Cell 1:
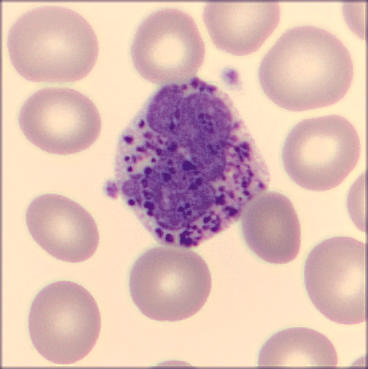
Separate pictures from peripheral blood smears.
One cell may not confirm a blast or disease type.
Basophil.
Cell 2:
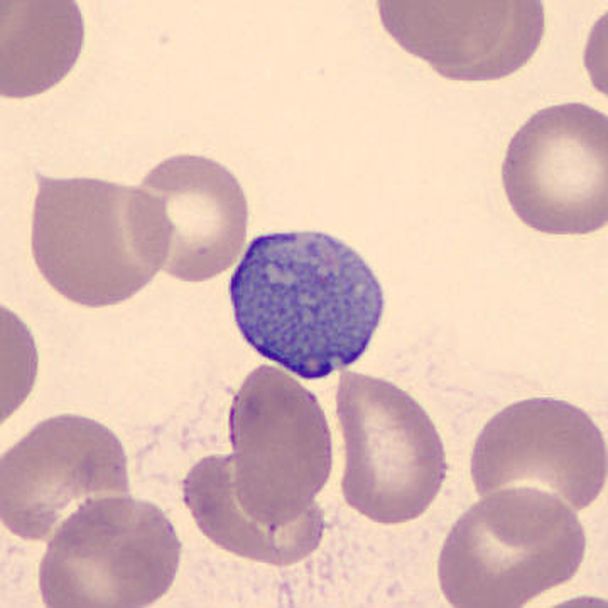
Giant platelet.
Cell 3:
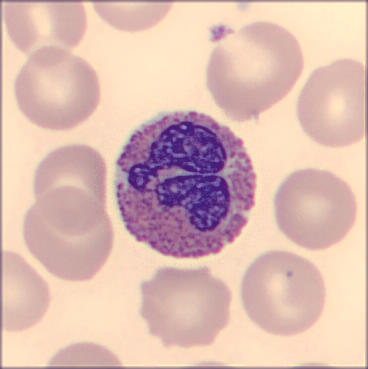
Eosinophil.
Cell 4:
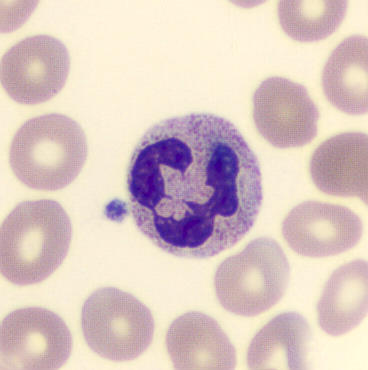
Neutrophil.
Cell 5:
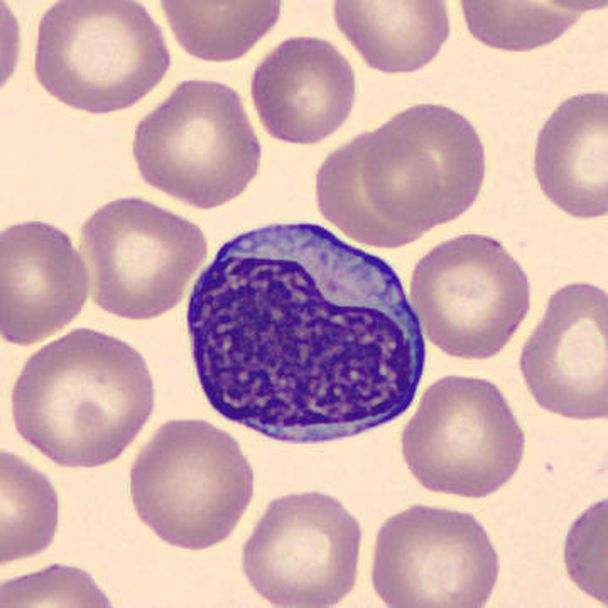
Marginal zone lymphoma cell.
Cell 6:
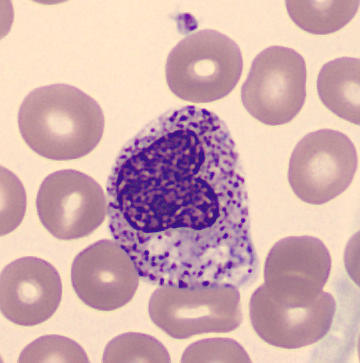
Metamyelocyte.